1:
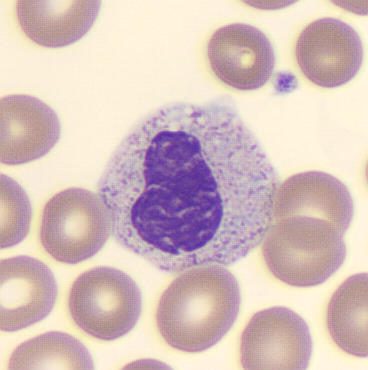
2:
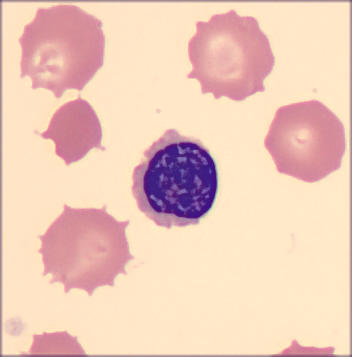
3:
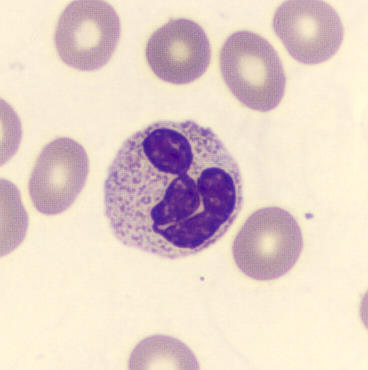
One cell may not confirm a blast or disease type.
Separate pictures from peripheral blood smears.
1: metamyelocyte
2: erythroblast
3: neutrophil